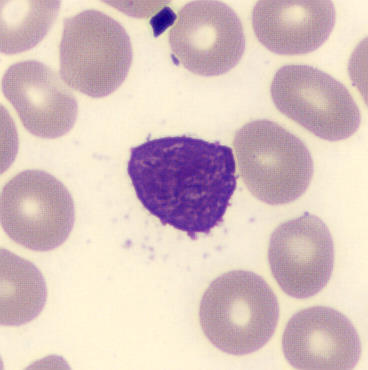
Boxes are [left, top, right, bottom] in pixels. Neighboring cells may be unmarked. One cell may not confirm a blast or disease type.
Peripheral blood smear.
Lysed cell: [126, 132, 239, 237]